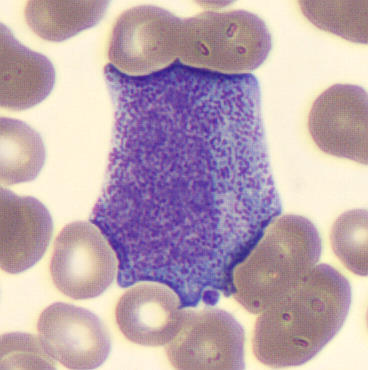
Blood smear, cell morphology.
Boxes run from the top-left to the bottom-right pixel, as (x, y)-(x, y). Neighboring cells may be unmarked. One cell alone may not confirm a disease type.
Promyelocyte: (88, 41)-(283, 317)